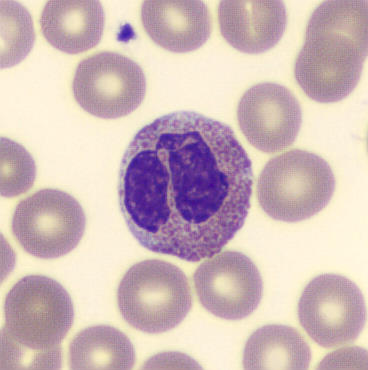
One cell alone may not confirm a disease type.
Microscope photo of a blood film.
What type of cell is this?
Eosinophil.